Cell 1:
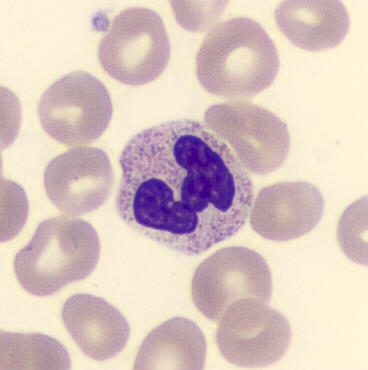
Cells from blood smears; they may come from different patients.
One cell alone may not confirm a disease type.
Neutrophil.
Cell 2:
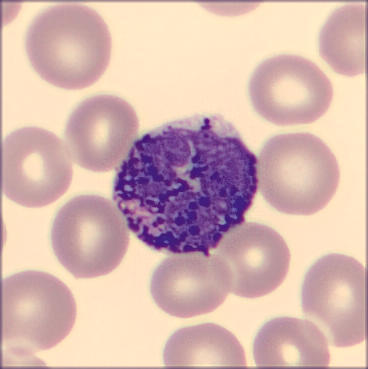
Basophil.
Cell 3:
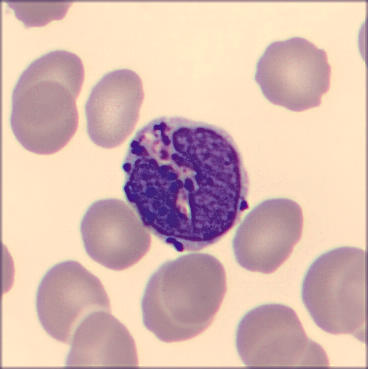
Basophil.